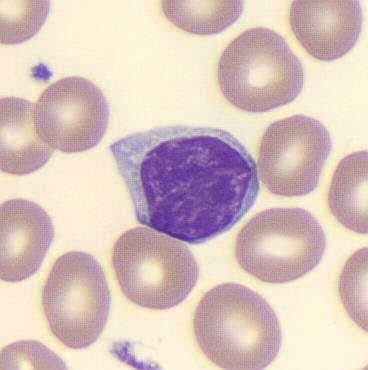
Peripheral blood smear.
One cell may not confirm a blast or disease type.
This is a chronic lymphocytic leukemia cell.